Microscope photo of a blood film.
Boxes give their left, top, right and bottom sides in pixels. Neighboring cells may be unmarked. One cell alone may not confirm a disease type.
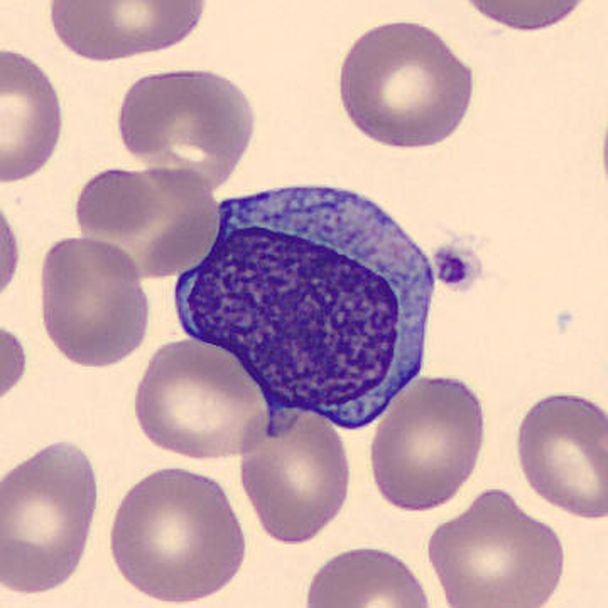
left=174, top=183, right=434, bottom=430: myeloblast